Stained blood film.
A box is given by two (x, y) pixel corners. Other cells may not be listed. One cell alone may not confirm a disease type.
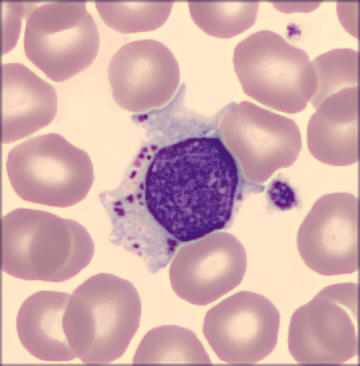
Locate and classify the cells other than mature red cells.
Large granular lymphocyte: (99, 108)-(241, 273)